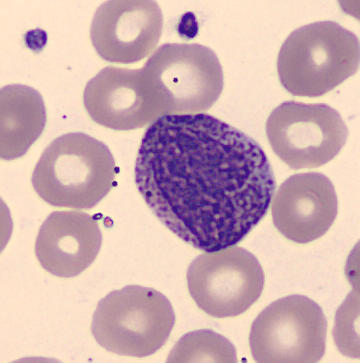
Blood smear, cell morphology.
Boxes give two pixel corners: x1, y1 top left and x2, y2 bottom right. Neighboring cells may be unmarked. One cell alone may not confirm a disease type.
Metamyelocyte: x1=132 y1=110 x2=274 y2=254